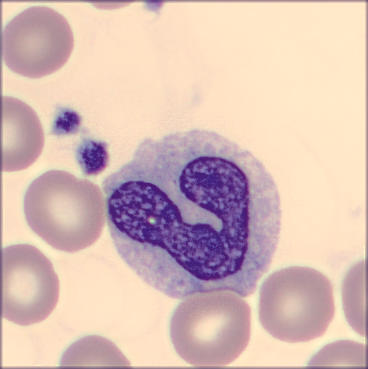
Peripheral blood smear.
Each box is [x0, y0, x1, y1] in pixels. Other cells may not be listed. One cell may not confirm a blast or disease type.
[103, 126, 282, 300]: monocyte